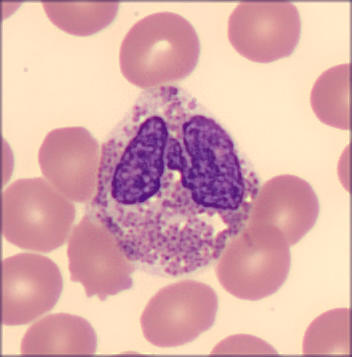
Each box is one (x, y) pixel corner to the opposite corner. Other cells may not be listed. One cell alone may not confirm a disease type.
Peripheral blood smear.
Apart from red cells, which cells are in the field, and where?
Eosinophil: (93, 81) to (254, 281)